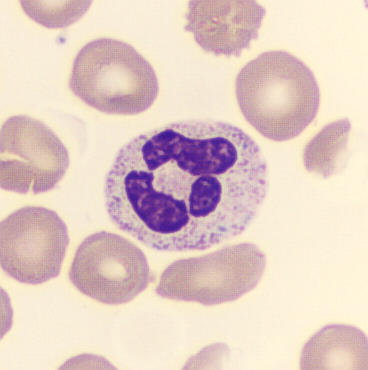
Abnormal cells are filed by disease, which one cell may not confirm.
Peripheral blood smear.
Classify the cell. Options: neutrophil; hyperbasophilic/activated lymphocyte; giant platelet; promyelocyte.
This is a neutrophil.